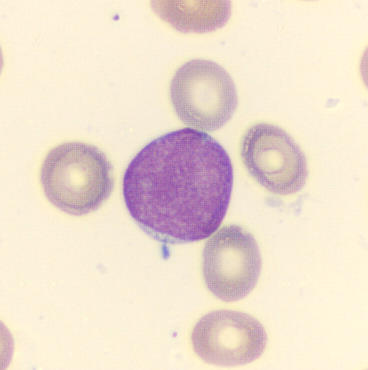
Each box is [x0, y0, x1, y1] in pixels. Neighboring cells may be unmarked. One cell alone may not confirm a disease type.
Blood smear, cell morphology.
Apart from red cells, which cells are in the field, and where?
Lymphoblast: [121, 124, 237, 245]